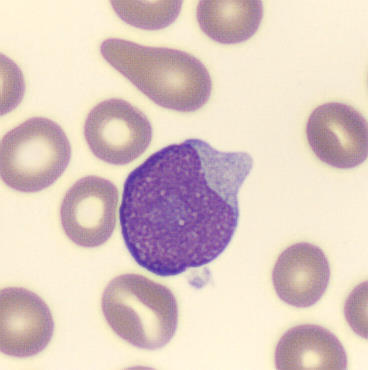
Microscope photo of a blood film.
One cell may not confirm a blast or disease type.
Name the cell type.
Undifferentiated blast.